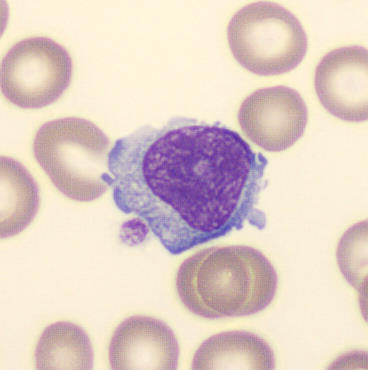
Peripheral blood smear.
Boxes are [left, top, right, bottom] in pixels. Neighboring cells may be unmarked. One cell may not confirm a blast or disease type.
Hyperbasophilic/activated lymphocyte: [105, 111, 269, 257]